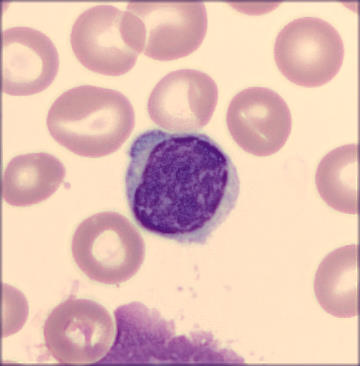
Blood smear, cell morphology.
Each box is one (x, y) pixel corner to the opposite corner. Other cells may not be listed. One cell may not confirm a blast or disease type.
Chronic lymphocytic leukemia cell: (124, 128) to (239, 245)